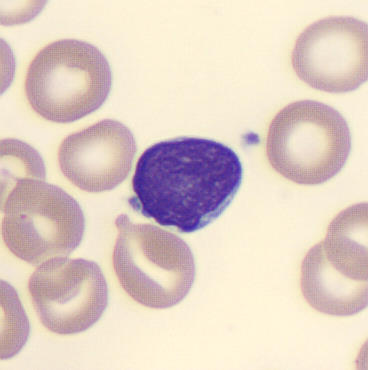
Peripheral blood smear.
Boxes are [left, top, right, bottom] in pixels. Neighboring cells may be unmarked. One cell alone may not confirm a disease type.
[128, 132, 245, 233]: lymphoblast